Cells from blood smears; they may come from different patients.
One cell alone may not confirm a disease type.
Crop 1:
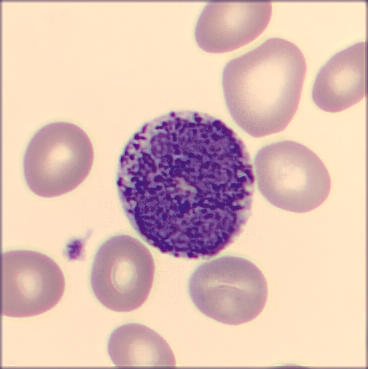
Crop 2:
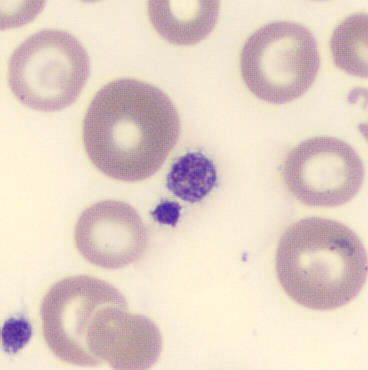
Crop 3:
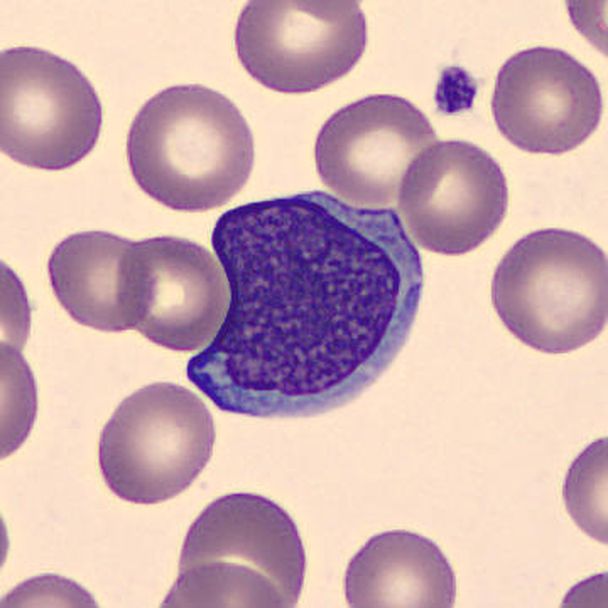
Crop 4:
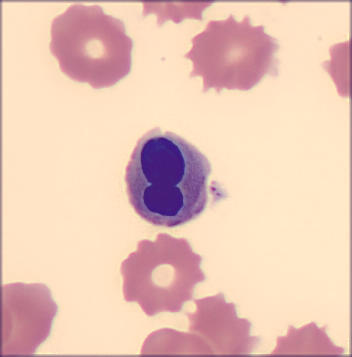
Crop 1: basophil
Crop 2: giant platelet
Crop 3: myeloblast
Crop 4: erythroblast